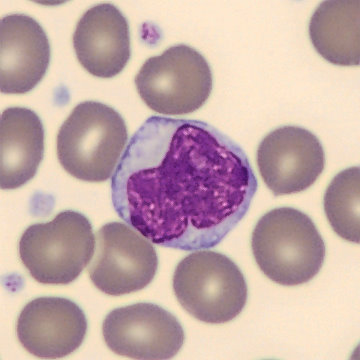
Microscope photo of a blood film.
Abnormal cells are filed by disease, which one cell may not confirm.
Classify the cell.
Follicular lymphoma cell.